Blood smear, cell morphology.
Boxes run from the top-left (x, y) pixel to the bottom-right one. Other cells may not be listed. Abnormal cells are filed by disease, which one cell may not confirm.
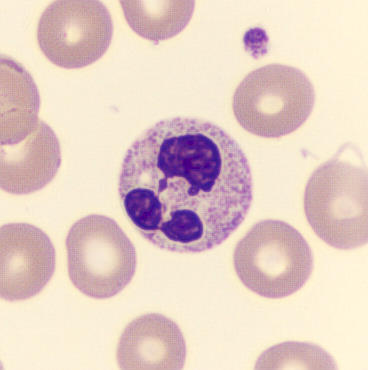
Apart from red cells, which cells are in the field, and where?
Neutrophil: (117, 113) to (256, 256)